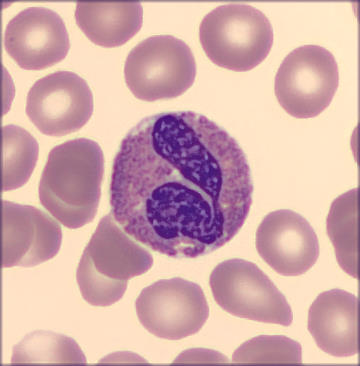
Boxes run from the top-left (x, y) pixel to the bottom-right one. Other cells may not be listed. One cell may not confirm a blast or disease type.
Stained blood film.
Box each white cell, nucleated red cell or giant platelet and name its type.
Eosinophil: (108, 109) to (254, 260)